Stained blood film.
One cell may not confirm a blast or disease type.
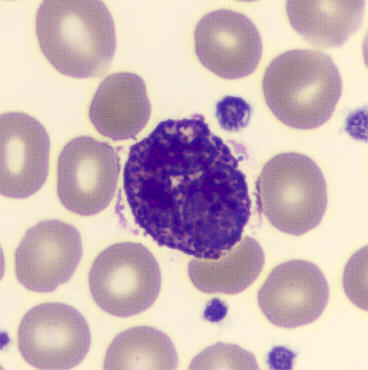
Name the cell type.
The cell is a basophil.